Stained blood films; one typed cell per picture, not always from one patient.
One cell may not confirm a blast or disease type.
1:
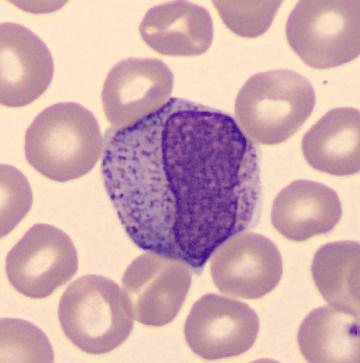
Myelocyte.
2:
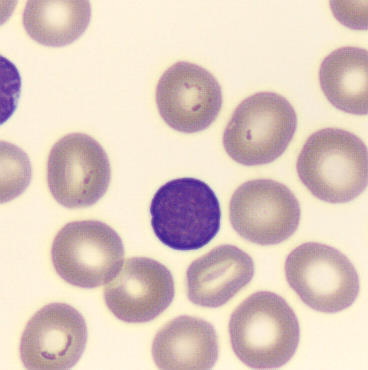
Follicular lymphoma cell.